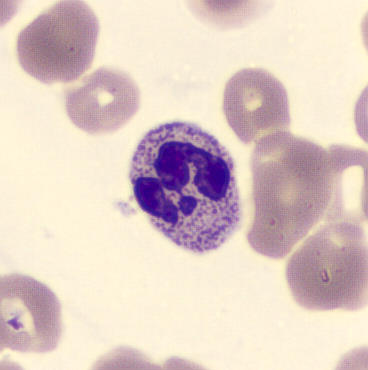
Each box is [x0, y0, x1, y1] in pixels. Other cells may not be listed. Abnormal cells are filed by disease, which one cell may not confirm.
Microscope photo of a blood film.
[126, 117, 244, 256]: neutrophil